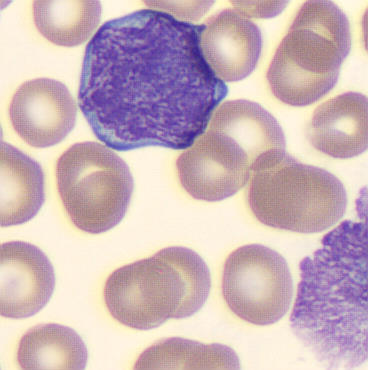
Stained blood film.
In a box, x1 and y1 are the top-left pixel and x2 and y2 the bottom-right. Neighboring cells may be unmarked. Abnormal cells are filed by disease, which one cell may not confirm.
x1=74 y1=6 x2=228 y2=156: mantle cell lymphoma cell